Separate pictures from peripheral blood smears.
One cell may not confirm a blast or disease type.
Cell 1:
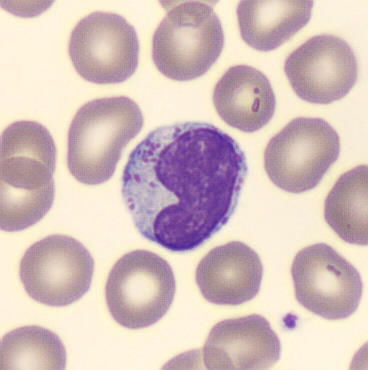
Large granular lymphocyte.
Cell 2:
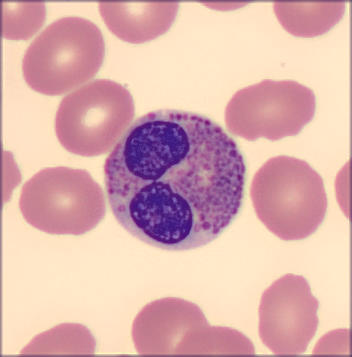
Eosinophil.
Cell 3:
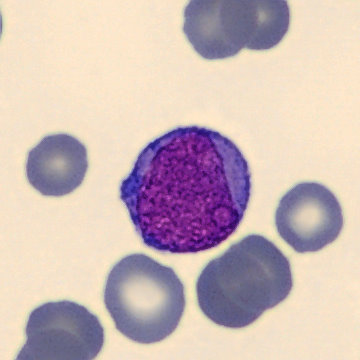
Undifferentiated blast.
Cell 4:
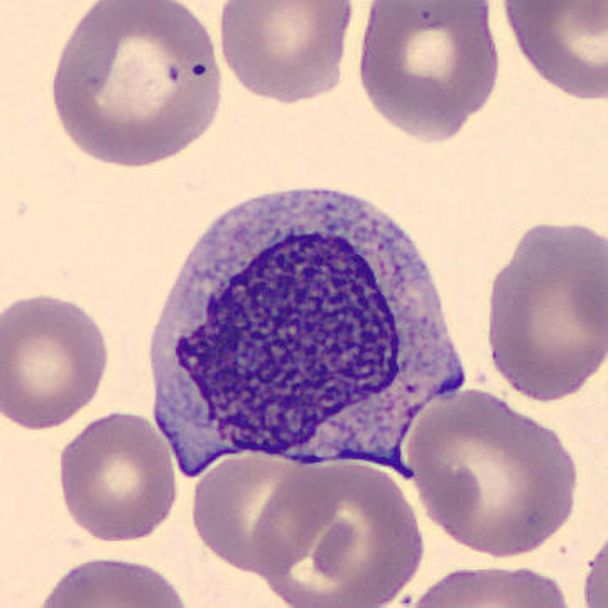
Hyperbasophilic/activated lymphocyte.